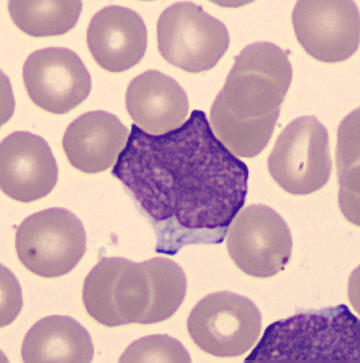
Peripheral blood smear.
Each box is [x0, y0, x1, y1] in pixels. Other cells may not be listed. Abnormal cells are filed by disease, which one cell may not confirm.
[112, 110, 251, 257]: mantle cell lymphoma cell